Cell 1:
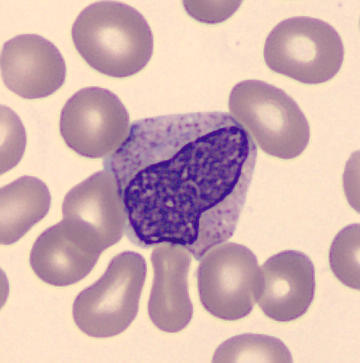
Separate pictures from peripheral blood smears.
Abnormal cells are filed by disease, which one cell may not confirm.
Metamyelocyte.
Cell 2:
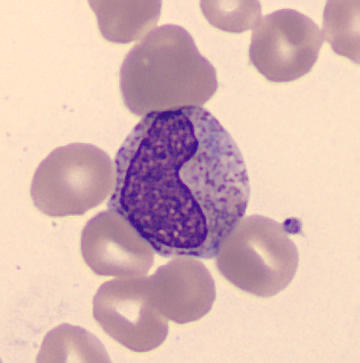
Metamyelocyte.